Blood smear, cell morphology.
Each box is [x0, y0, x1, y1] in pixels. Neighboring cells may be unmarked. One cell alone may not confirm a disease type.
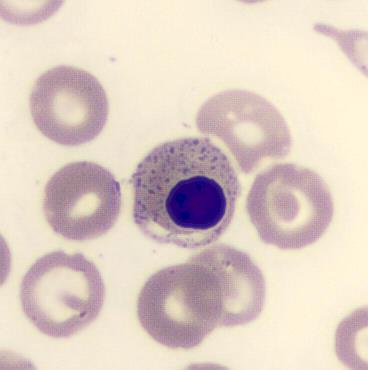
[130, 135, 239, 248]: erythroblast